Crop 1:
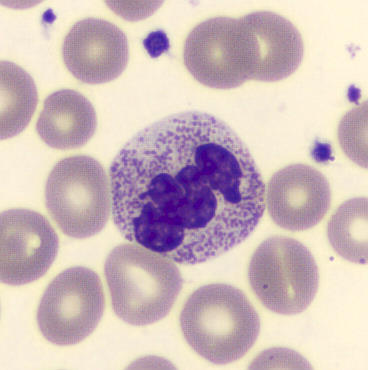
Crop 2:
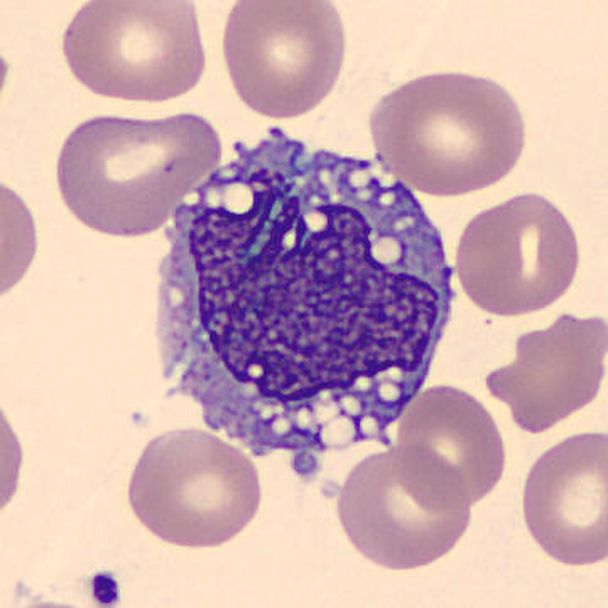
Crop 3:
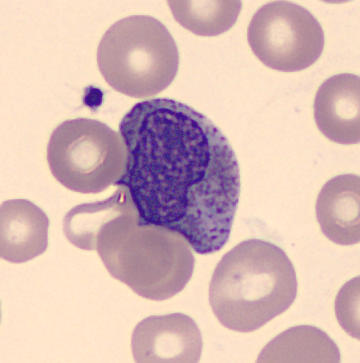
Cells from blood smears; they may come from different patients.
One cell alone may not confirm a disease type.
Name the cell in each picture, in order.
Crop 1: neutrophil
Crop 2: monoblast
Crop 3: myelocyte